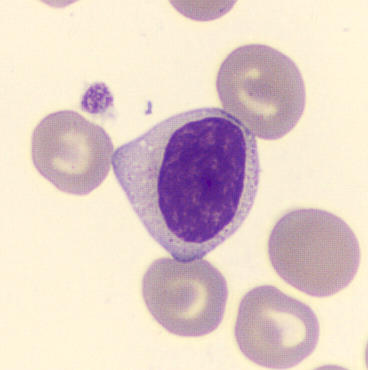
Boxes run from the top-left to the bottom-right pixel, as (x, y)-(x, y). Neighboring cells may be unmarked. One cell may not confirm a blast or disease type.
Microscope photo of a blood film.
(114, 100)-(261, 256): large granular lymphocyte